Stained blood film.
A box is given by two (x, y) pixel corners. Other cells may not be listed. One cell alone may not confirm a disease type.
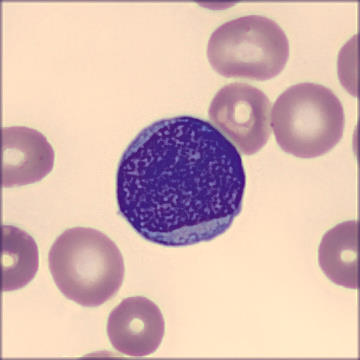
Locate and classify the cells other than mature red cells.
Undifferentiated blast: (113, 113)-(249, 250)